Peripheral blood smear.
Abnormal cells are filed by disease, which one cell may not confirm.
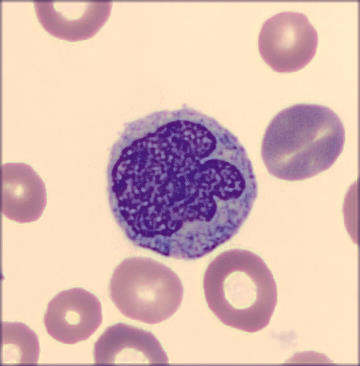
Monocyte.